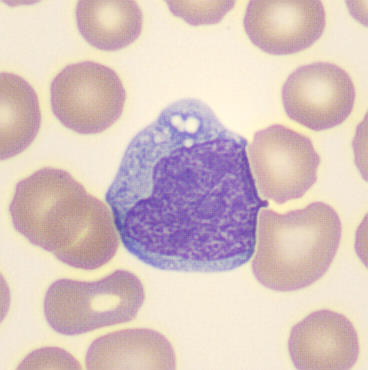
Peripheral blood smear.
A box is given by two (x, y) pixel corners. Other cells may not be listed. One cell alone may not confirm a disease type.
(101, 98)-(264, 276): myeloblast